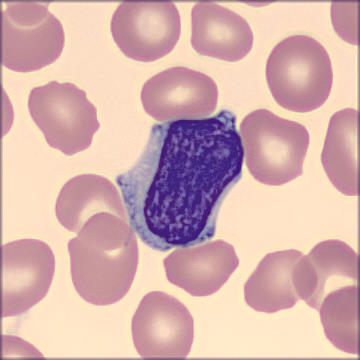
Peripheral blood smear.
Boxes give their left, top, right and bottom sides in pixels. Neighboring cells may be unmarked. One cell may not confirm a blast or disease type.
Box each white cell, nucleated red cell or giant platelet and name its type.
Chronic lymphocytic leukemia cell: left=120, top=108, right=246, bottom=253